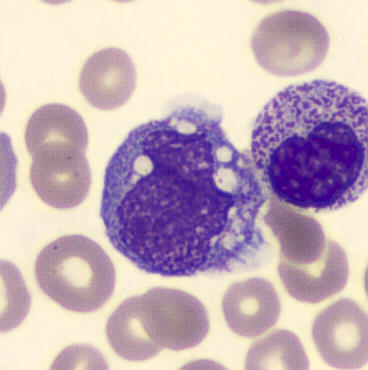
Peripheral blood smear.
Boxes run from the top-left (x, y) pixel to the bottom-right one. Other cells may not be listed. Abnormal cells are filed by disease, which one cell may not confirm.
Monocyte: (94, 100) to (267, 279)